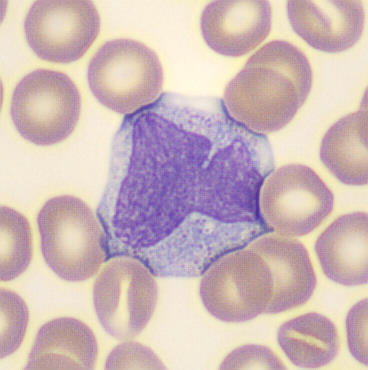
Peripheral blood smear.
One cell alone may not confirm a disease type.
Cell type: monocyte.